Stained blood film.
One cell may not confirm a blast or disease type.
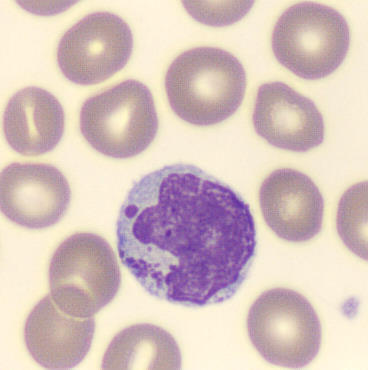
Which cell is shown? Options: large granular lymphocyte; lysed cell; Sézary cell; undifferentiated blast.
This is a large granular lymphocyte.